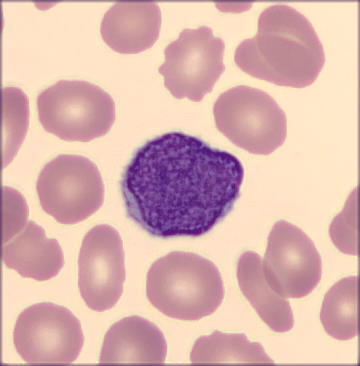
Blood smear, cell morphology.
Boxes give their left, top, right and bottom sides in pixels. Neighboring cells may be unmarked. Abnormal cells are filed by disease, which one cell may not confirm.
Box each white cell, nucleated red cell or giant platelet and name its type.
Lymphoblast: left=119, top=129, right=244, bottom=240